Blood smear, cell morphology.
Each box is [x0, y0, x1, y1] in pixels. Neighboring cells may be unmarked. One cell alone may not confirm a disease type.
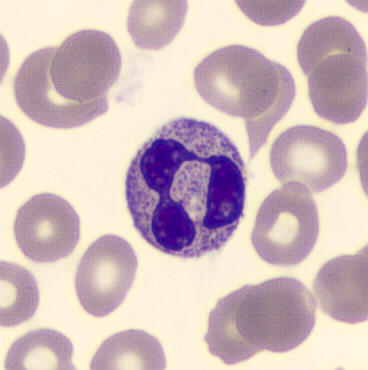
Neutrophil: [123, 116, 249, 261]